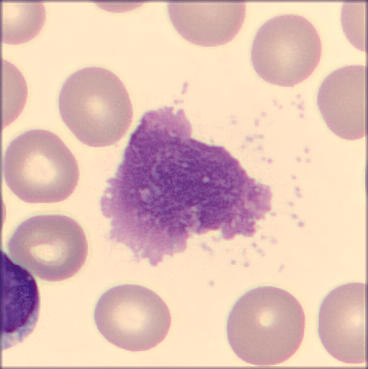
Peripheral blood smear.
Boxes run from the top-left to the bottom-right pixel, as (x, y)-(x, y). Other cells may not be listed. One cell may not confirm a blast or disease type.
Lysed cell: (98, 108)-(264, 265)